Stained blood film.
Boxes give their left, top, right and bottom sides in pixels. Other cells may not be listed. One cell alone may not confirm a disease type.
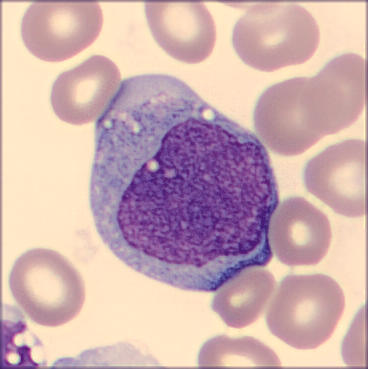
left=86, top=70, right=277, bottom=295: monoblast